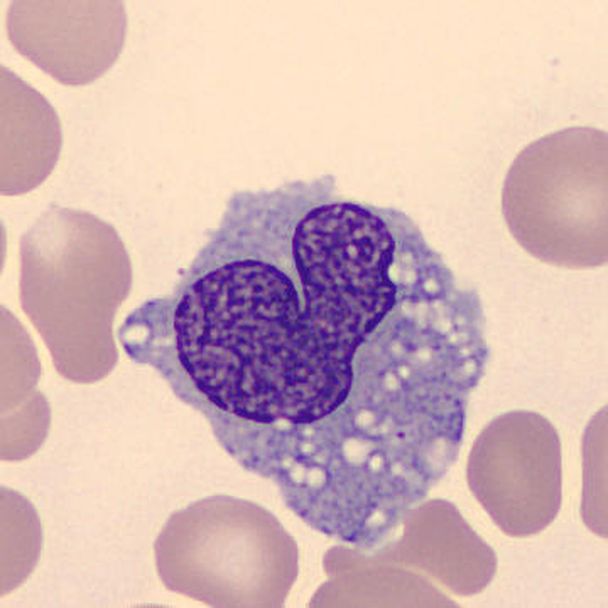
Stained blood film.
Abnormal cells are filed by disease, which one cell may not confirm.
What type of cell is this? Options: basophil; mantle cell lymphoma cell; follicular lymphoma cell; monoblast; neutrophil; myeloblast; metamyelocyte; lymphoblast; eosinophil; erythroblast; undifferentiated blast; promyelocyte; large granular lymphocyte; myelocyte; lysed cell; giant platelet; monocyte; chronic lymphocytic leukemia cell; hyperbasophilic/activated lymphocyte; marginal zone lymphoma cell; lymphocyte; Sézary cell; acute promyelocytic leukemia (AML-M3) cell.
This is a monocyte.